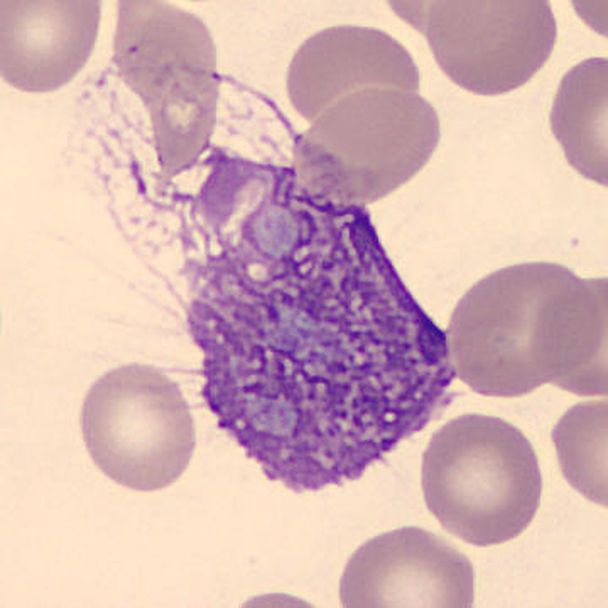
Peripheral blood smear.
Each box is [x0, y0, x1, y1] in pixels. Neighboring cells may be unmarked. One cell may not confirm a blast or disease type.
[168, 74, 457, 500]: lysed cell